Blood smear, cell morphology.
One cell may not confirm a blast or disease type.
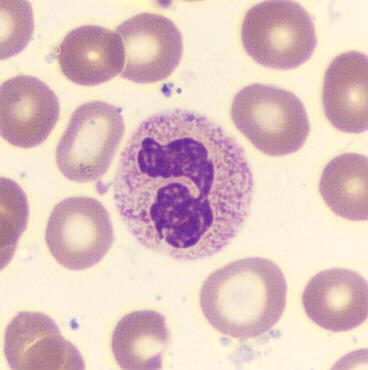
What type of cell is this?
Neutrophil.